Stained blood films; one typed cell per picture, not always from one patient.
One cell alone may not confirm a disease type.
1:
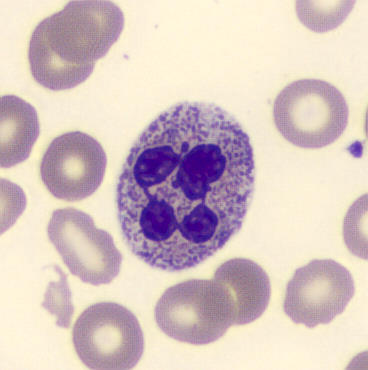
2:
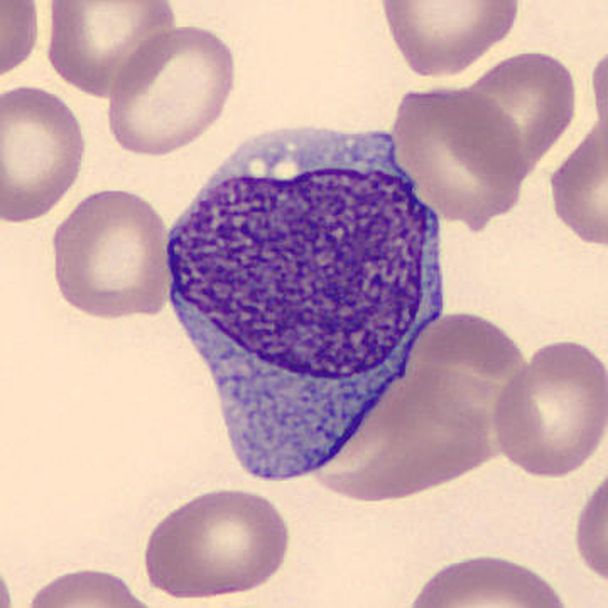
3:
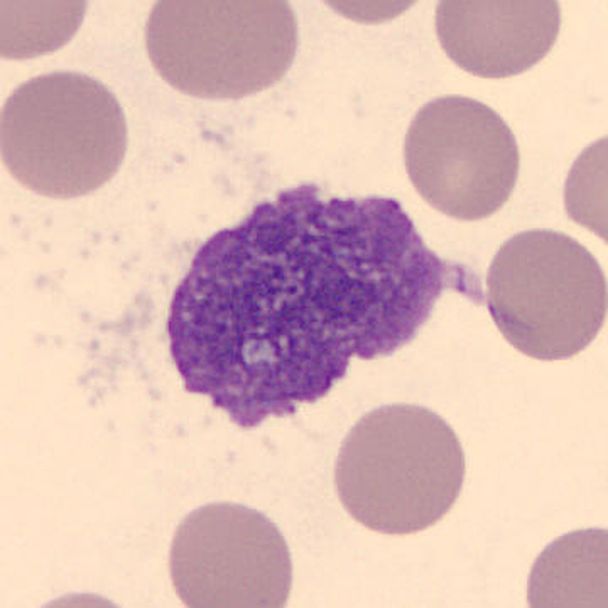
1: neutrophil
2: myeloblast
3: lysed cell